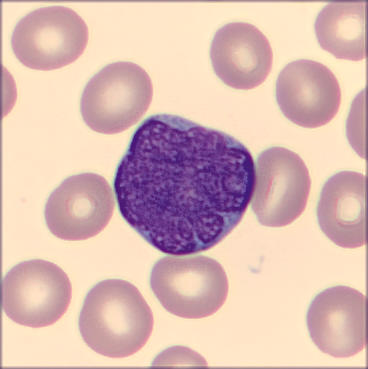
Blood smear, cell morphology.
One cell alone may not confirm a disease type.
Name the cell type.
This is a lymphoblast.